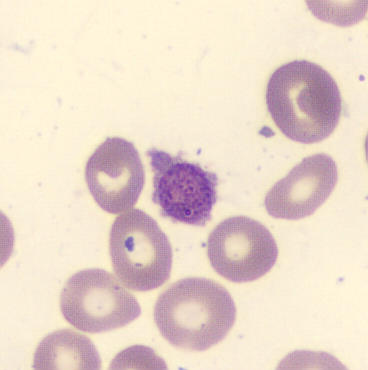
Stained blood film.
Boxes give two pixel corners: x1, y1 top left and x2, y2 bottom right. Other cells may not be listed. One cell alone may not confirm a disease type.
x1=148 y1=147 x2=222 y2=227: giant platelet